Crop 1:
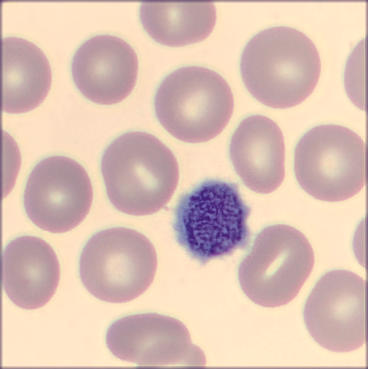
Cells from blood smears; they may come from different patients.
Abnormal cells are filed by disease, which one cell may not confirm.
Giant platelet.
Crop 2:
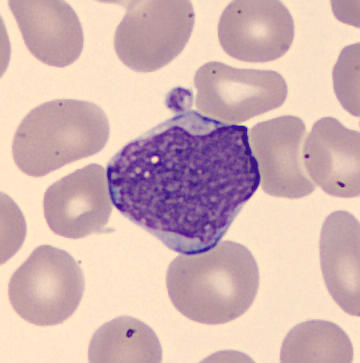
Mantle cell lymphoma cell.
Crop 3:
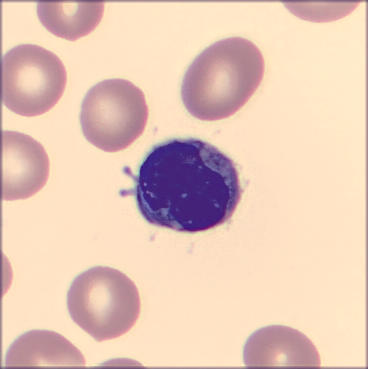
Erythroblast.
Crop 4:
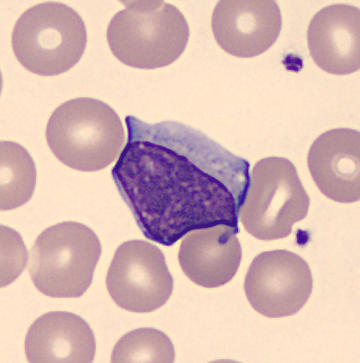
Hyperbasophilic/activated lymphocyte.